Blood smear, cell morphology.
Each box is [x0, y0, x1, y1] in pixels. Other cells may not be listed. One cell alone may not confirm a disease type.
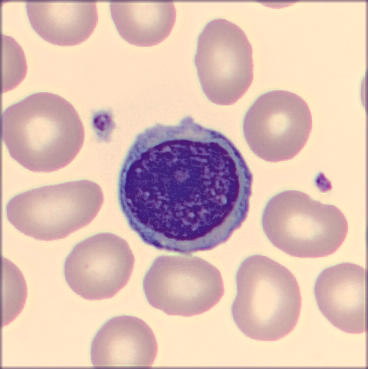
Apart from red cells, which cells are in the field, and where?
Chronic lymphocytic leukemia cell: [115, 117, 254, 255]